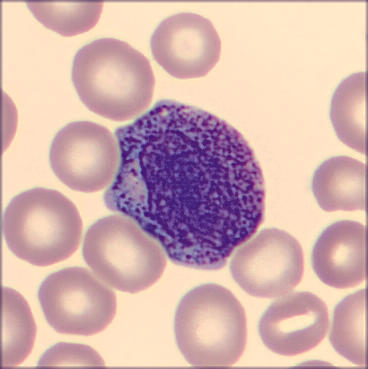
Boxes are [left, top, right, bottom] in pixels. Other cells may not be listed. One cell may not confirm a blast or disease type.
Microscope photo of a blood film.
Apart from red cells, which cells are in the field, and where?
Myelocyte: [103, 99, 266, 270]